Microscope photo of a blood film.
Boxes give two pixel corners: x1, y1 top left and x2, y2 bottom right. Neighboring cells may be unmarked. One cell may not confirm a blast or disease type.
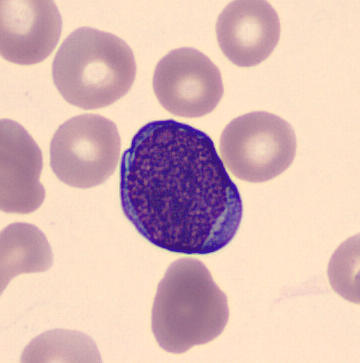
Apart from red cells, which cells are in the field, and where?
Undifferentiated blast: x1=117 y1=118 x2=243 y2=256